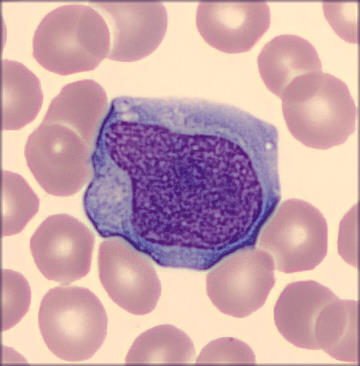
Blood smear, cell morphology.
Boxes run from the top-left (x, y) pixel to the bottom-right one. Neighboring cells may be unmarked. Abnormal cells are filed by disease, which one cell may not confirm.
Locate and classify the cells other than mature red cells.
Hyperbasophilic/activated lymphocyte: (83, 97) to (276, 273)